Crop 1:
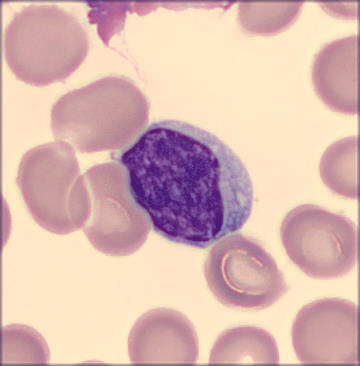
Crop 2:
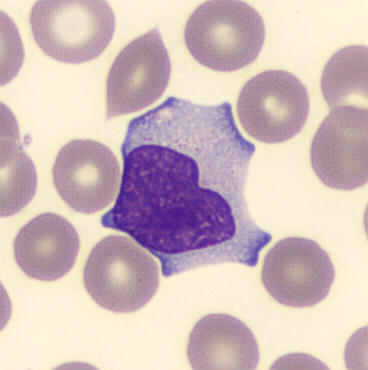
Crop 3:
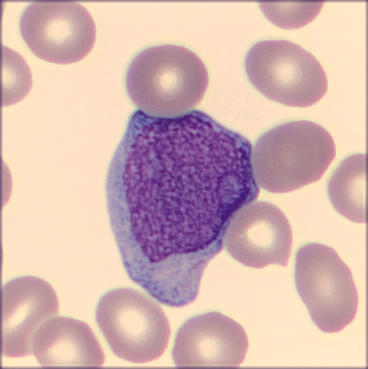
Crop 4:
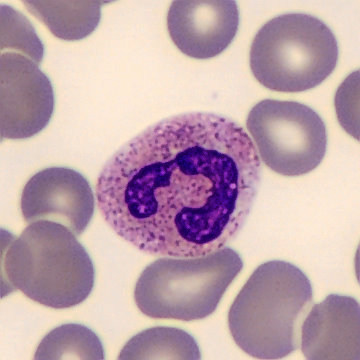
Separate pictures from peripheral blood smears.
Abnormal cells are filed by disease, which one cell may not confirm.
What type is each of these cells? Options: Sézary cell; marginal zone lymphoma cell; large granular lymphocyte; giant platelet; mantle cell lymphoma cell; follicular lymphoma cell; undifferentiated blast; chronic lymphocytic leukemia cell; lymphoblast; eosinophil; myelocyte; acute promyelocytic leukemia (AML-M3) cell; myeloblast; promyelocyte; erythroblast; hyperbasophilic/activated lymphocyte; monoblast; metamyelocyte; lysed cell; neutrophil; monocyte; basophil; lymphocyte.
Crop 1: chronic lymphocytic leukemia cell
Crop 2: hyperbasophilic/activated lymphocyte
Crop 3: myeloblast
Crop 4: neutrophil